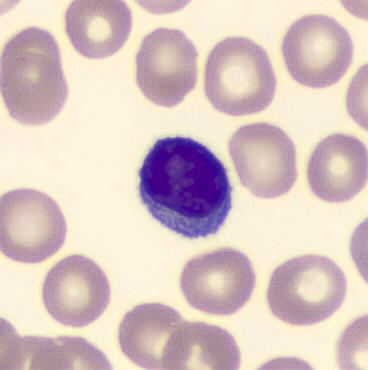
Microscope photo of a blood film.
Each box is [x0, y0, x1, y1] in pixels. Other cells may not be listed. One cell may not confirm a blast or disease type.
[135, 132, 235, 241]: marginal zone lymphoma cell